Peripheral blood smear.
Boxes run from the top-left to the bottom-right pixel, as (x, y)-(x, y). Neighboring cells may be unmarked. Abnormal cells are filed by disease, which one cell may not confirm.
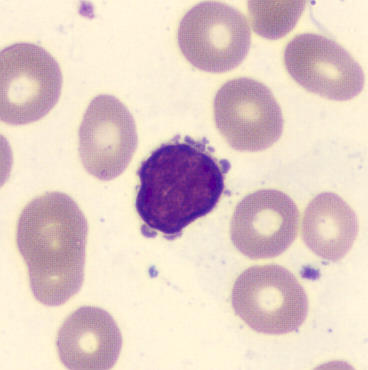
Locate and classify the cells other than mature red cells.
Lymphocyte: (133, 132)-(226, 241)